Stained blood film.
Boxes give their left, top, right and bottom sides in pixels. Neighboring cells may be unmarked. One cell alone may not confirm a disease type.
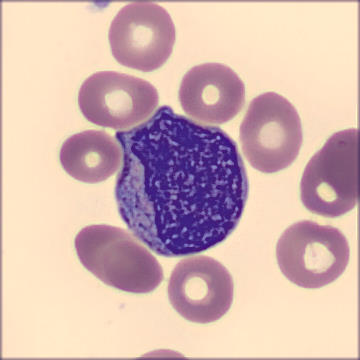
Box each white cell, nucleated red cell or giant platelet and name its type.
Acute promyelocytic leukemia (AML-M3) cell: left=111, top=106, right=251, bottom=258